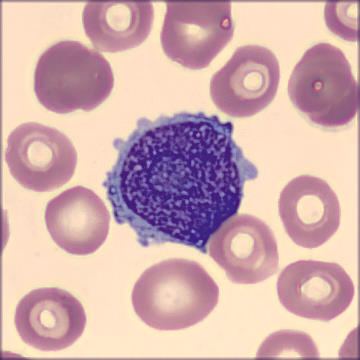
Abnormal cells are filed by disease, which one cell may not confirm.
Stained blood film.
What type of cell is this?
Undifferentiated blast.